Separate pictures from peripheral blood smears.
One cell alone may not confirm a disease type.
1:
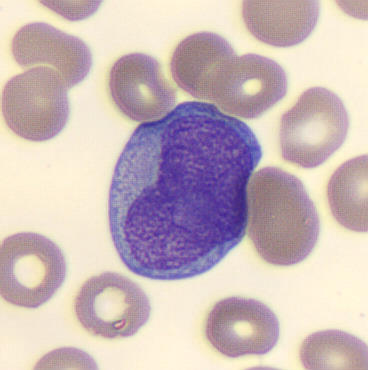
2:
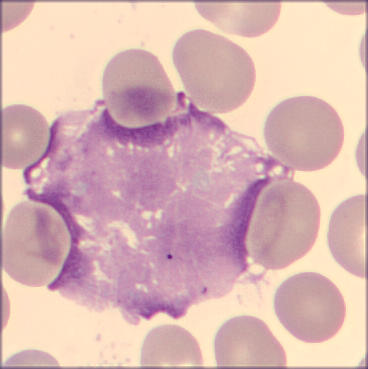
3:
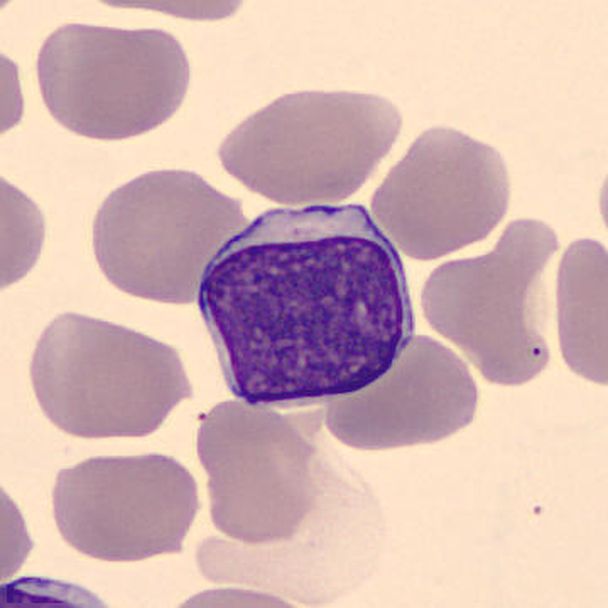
1: myeloblast
2: lysed cell
3: marginal zone lymphoma cell